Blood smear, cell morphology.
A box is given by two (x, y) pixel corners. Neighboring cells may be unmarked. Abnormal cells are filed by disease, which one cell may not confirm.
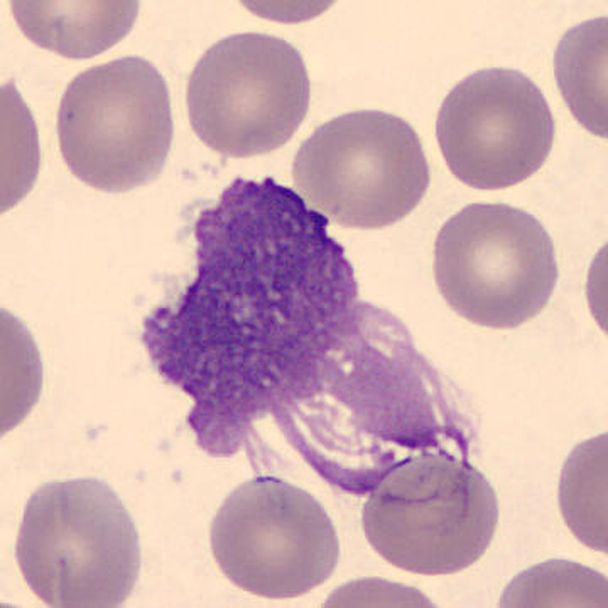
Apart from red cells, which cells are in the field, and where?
Lysed cell: (142, 176)-(364, 450)